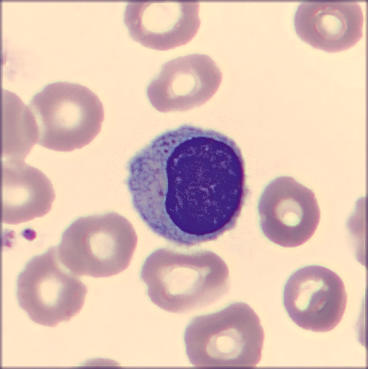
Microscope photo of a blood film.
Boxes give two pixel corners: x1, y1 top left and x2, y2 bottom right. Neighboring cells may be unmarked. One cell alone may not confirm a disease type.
Large granular lymphocyte: x1=124 y1=122 x2=247 y2=247